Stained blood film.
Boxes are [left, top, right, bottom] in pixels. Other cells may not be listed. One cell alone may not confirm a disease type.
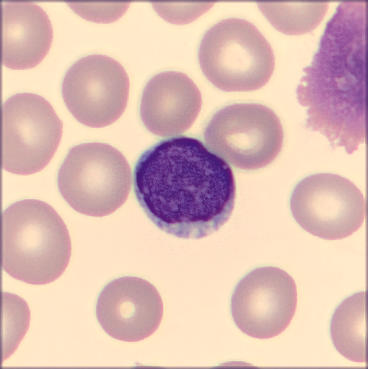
[131, 135, 236, 239]: chronic lymphocytic leukemia cell
[294, 3, 364, 162]: lysed cell